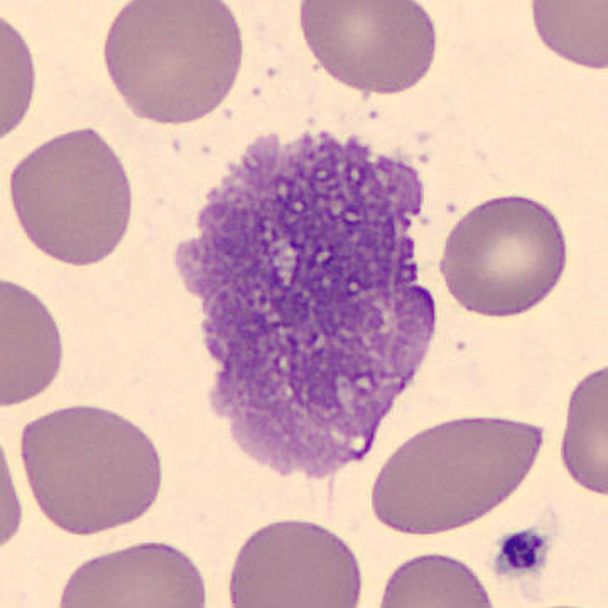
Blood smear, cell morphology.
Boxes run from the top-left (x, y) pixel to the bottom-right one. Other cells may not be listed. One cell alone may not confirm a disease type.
(180, 132) to (436, 481): lysed cell